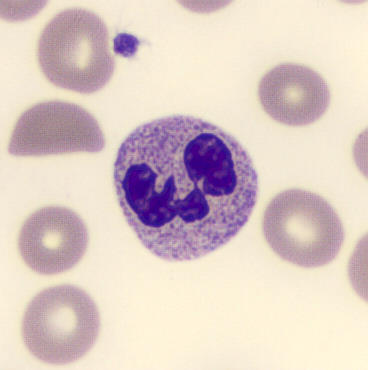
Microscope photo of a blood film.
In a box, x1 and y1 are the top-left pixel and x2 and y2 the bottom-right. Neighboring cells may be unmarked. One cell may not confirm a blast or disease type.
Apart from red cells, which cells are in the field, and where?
Neutrophil: x1=112 y1=113 x2=261 y2=265